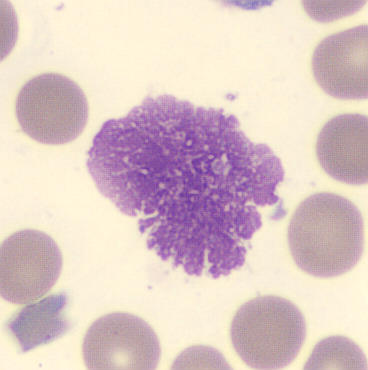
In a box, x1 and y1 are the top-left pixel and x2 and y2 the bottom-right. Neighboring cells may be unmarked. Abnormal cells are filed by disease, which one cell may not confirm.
Peripheral blood smear.
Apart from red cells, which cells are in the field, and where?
Lysed cell: x1=82 y1=91 x2=286 y2=281